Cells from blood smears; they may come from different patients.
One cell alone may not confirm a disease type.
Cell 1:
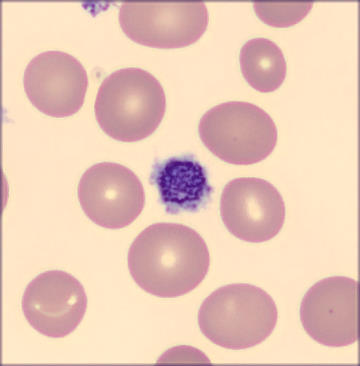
Giant platelet.
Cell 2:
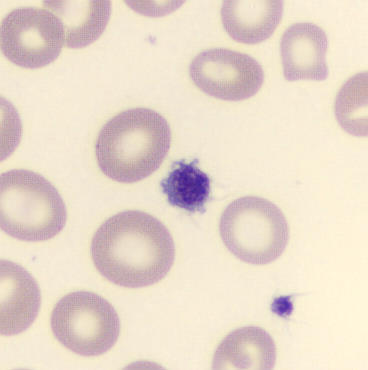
Giant platelet.